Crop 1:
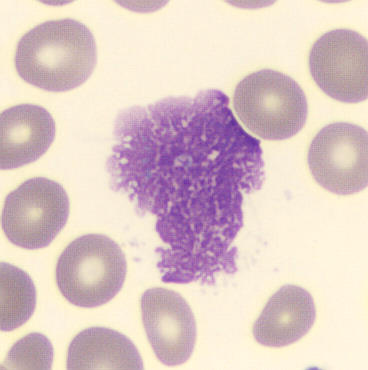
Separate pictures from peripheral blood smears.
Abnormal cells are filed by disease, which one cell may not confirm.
Lysed cell.
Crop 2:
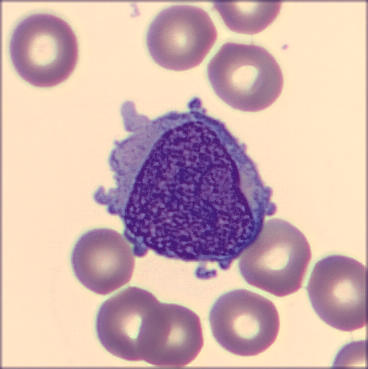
Lymphoblast.
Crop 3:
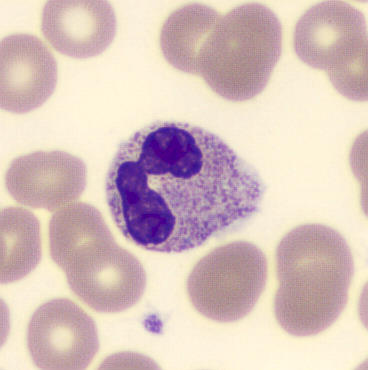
Neutrophil.
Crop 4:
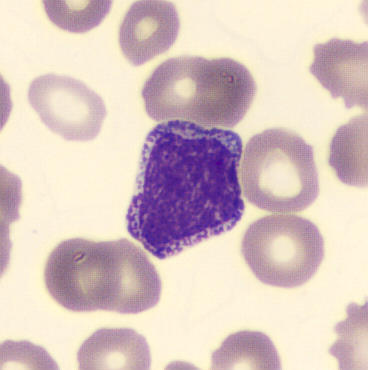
Myelocyte.
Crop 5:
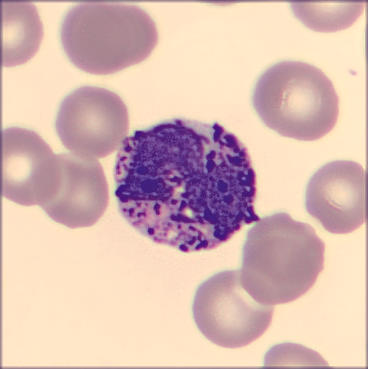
Basophil.
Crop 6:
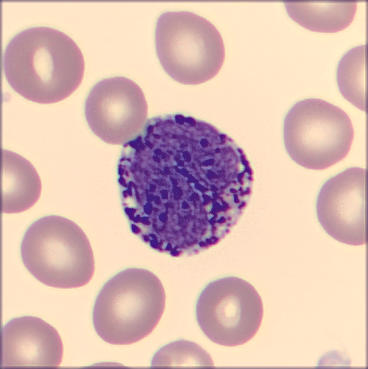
Basophil.
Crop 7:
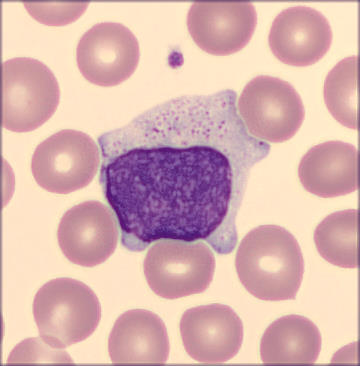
Large granular lymphocyte.
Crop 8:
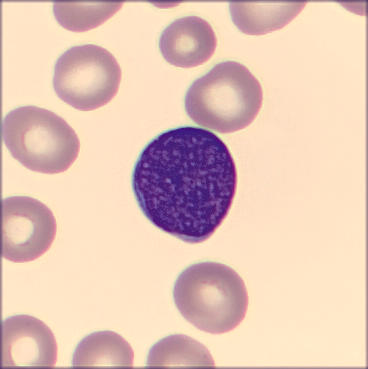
Lymphoblast.